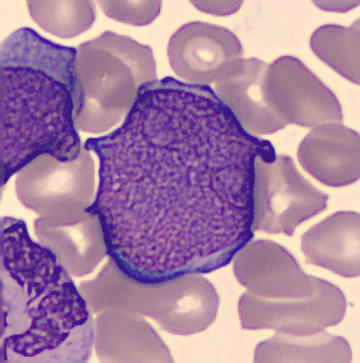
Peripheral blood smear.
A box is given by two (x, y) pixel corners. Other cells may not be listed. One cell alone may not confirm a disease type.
Myeloblast: (89, 72)-(261, 284)